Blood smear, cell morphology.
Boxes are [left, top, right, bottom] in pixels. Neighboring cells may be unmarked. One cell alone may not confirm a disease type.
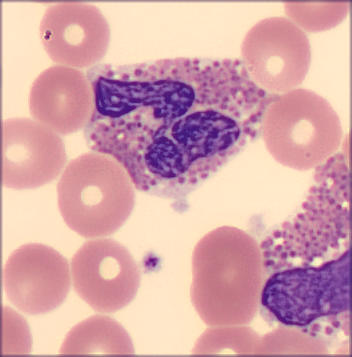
Eosinophil: [82, 53, 263, 204]
Eosinophil: [259, 127, 351, 356]